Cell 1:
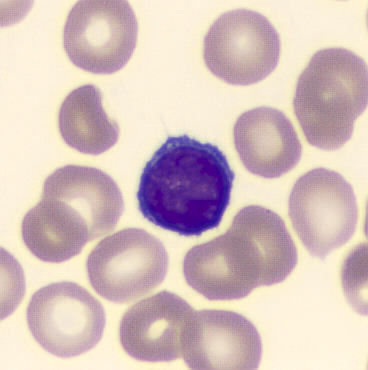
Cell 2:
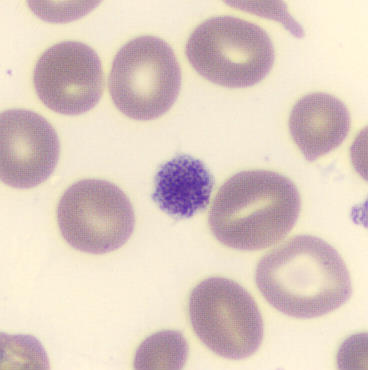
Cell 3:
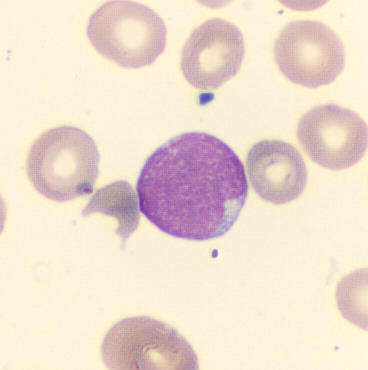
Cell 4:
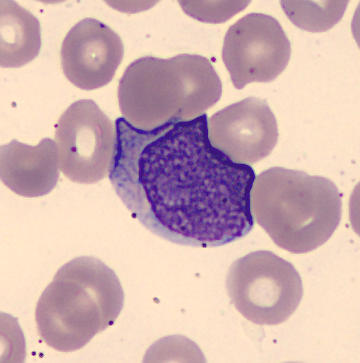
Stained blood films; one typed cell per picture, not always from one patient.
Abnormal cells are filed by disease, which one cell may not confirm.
Cell 1: marginal zone lymphoma cell
Cell 2: giant platelet
Cell 3: lymphoblast
Cell 4: myeloblast